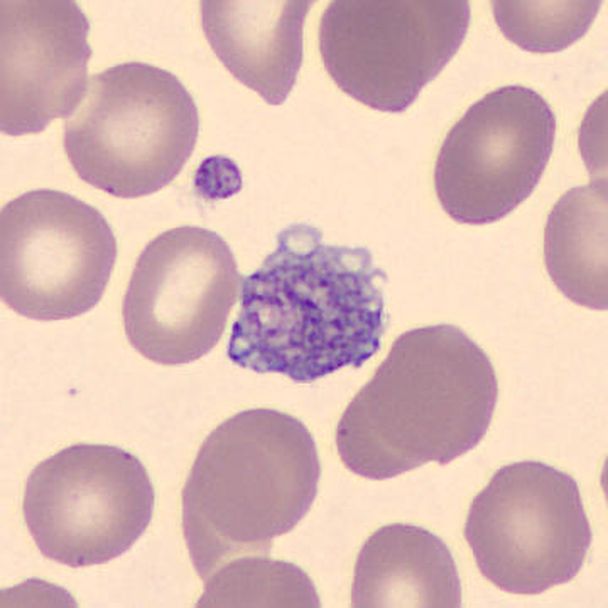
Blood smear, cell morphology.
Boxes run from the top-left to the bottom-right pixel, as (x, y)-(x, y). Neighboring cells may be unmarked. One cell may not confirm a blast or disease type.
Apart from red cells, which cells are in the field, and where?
Giant platelet: (224, 229)-(394, 387)